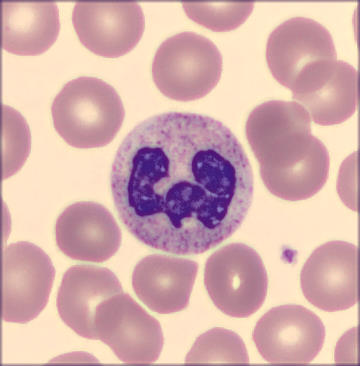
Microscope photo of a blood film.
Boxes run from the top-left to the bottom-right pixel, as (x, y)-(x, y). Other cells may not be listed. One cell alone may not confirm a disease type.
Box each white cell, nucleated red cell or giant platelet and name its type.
Neutrophil: (109, 109)-(255, 258)